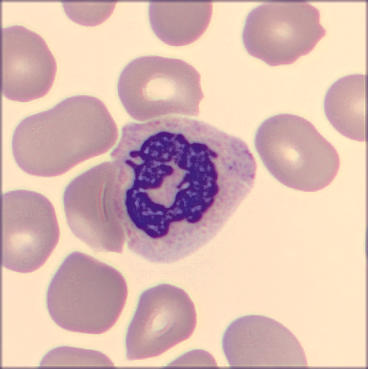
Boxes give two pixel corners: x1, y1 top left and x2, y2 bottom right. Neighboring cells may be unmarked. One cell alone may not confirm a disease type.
Blood smear, cell morphology.
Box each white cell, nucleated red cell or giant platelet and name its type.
Neutrophil: x1=103 y1=115 x2=255 y2=265